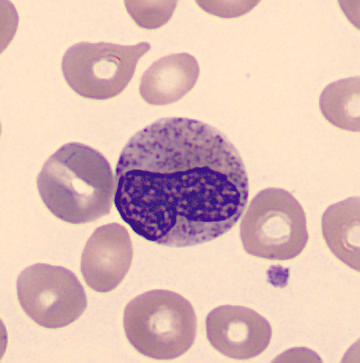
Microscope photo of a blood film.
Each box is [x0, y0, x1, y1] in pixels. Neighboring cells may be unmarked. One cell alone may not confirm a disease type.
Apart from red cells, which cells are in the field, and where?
Metamyelocyte: [111, 115, 251, 250]